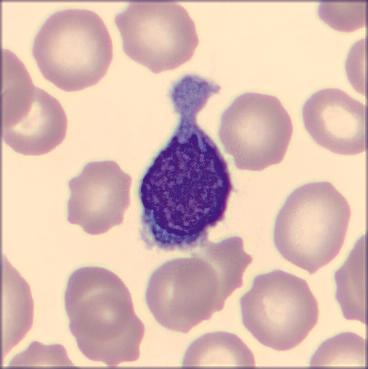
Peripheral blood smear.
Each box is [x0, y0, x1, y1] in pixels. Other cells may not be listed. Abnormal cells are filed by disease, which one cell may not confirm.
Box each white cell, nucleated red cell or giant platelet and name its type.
Lymphocyte: [135, 120, 233, 251]